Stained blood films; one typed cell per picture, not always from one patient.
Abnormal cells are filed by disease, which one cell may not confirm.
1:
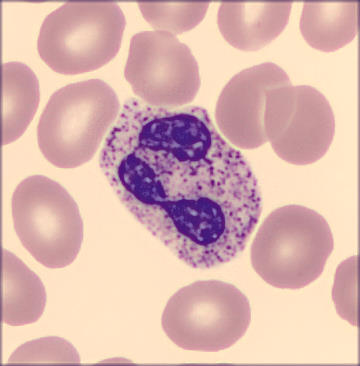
Neutrophil.
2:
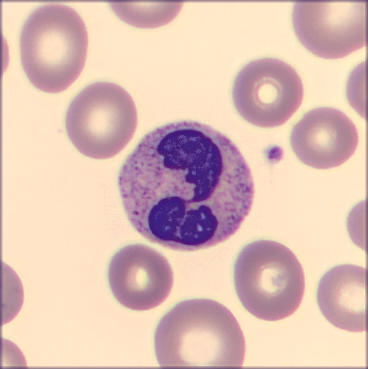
Neutrophil.